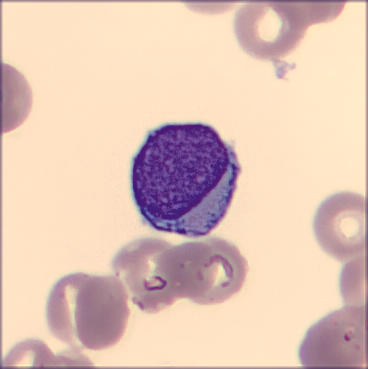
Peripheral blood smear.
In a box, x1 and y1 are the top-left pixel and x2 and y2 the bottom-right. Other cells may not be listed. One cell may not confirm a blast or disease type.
Lymphocyte: x1=128 y1=118 x2=241 y2=238